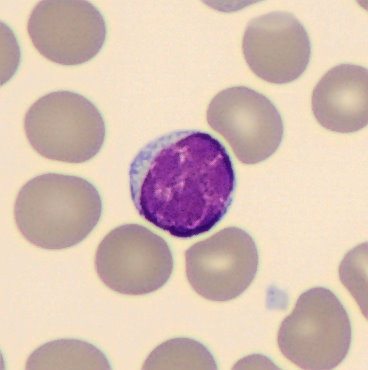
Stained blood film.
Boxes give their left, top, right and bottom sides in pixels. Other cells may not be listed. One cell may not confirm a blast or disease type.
left=127, top=125, right=238, bottom=240: chronic lymphocytic leukemia cell